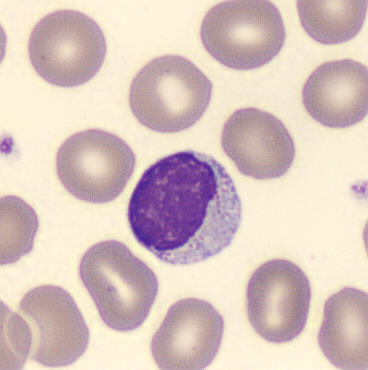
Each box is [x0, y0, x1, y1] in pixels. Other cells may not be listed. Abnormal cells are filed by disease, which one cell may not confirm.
Peripheral blood smear.
Large granular lymphocyte: [126, 147, 244, 268]